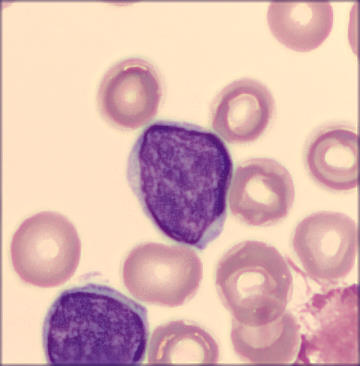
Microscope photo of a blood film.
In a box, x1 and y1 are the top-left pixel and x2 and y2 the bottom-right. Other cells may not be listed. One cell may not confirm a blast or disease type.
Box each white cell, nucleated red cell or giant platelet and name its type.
Chronic lymphocytic leukemia cell: x1=36 y1=275 x2=176 y2=366
Chronic lymphocytic leukemia cell: x1=125 y1=118 x2=234 y2=248